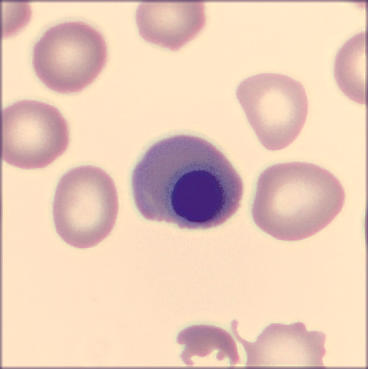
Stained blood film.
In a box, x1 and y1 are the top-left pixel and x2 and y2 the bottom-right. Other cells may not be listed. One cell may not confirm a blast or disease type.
Erythroblast: x1=129 y1=132 x2=243 y2=230